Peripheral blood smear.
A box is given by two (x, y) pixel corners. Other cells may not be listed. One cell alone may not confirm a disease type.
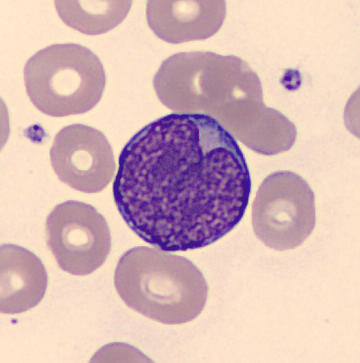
Lymphoblast: (110, 112)-(252, 255)